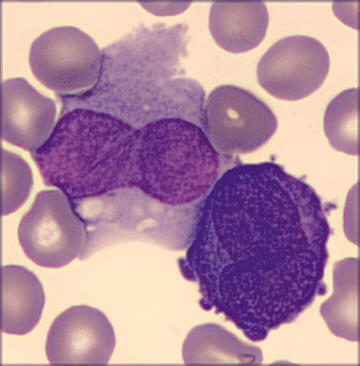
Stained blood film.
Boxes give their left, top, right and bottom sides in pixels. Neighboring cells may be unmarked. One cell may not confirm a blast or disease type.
Acute promyelocytic leukemia (AML-M3) cell: left=38, top=44, right=217, bottom=246
Acute promyelocytic leukemia (AML-M3) cell: left=180, top=159, right=331, bottom=339